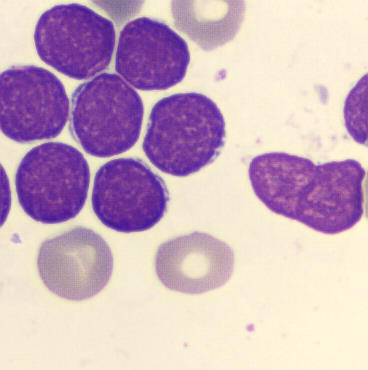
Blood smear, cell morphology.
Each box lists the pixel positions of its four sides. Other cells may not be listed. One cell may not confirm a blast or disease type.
7 cells are marked: follicular lymphoma cell (7).
Follicular lymphoma cell: left=0, top=65, right=48, bottom=120
Follicular lymphoma cell: left=3, top=131, right=80, bottom=221
Follicular lymphoma cell: left=34, top=0, right=114, bottom=74
Follicular lymphoma cell: left=69, top=84, right=144, bottom=144
Follicular lymphoma cell: left=88, top=148, right=170, bottom=245
Follicular lymphoma cell: left=113, top=15, right=191, bottom=91
Follicular lymphoma cell: left=141, top=78, right=231, bottom=168